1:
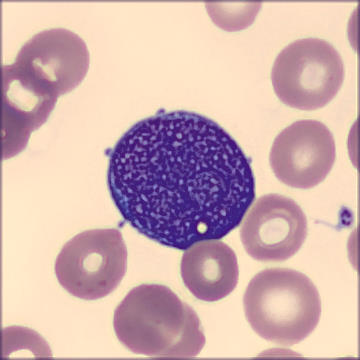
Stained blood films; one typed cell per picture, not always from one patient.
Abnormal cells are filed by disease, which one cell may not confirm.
Undifferentiated blast.
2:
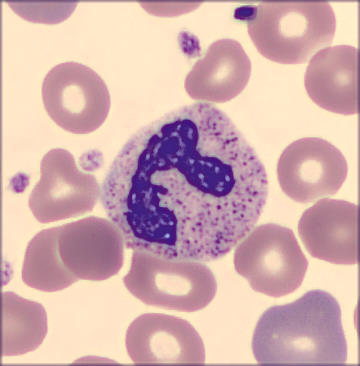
Neutrophil.
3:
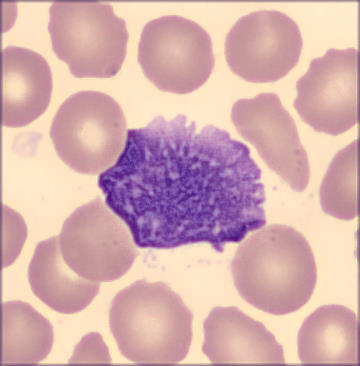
Lysed cell.